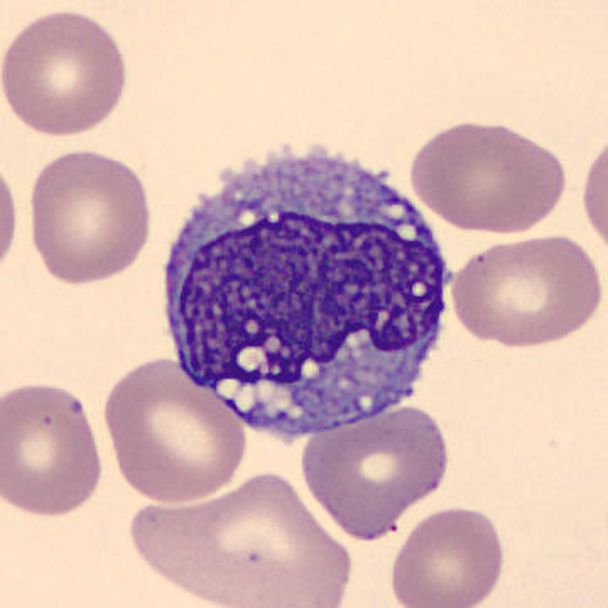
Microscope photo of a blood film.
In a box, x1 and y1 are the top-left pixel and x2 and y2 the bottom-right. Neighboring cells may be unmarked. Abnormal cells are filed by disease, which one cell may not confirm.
Monoblast: x1=159 y1=144 x2=454 y2=443